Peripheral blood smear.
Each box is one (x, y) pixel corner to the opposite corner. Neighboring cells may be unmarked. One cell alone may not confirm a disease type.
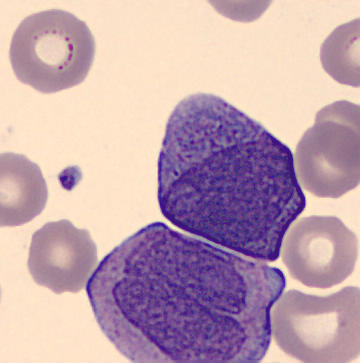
(86, 218) to (284, 363): acute promyelocytic leukemia (AML-M3) cell
(153, 92) to (303, 264): acute promyelocytic leukemia (AML-M3) cell